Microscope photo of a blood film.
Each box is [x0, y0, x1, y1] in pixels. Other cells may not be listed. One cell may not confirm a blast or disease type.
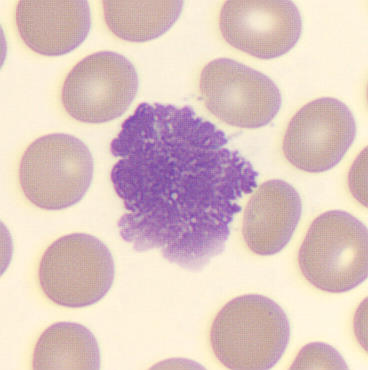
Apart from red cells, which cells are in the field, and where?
Lysed cell: [107, 98, 256, 271]